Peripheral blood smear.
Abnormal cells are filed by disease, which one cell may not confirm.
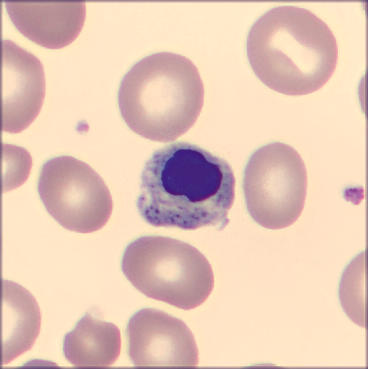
Cell type: erythroblast.